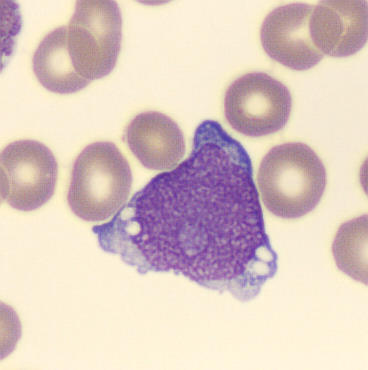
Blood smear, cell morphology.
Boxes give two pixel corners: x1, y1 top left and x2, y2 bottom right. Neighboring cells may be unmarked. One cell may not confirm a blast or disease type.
Undifferentiated blast: x1=0 y1=0 x2=23 y2=97
Undifferentiated blast: x1=93 y1=119 x2=283 y2=301